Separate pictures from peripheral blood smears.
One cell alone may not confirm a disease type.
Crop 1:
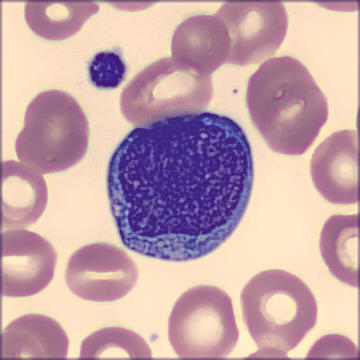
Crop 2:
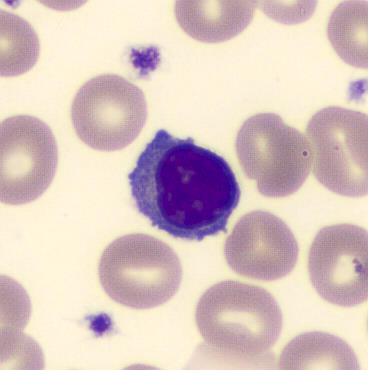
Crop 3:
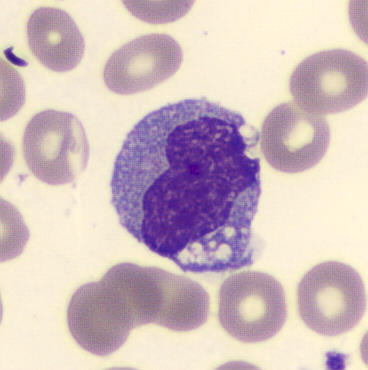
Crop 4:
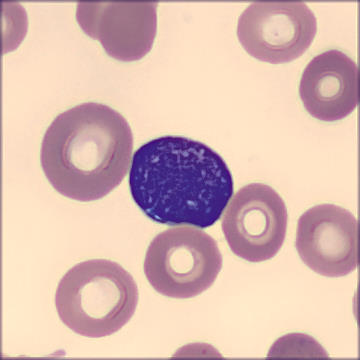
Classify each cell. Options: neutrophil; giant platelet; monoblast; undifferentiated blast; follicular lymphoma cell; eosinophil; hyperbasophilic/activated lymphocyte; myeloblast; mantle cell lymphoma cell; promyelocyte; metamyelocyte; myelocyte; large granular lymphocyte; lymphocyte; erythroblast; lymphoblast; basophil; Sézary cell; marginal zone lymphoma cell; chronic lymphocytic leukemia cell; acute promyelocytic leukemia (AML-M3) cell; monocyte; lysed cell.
Crop 1: myeloblast
Crop 2: lymphocyte
Crop 3: monocyte
Crop 4: undifferentiated blast